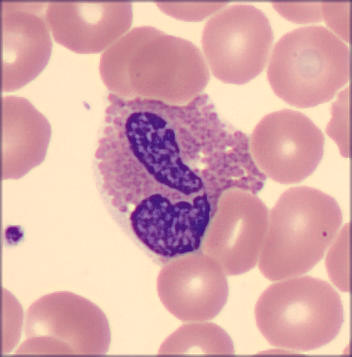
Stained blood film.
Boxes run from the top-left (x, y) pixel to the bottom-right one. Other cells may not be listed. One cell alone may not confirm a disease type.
(94, 92) to (260, 266): eosinophil